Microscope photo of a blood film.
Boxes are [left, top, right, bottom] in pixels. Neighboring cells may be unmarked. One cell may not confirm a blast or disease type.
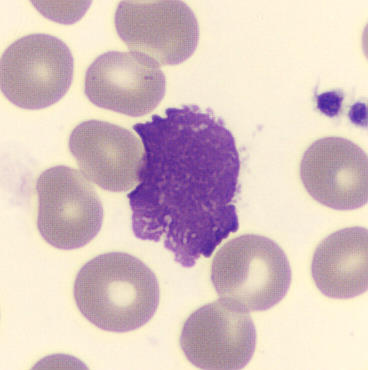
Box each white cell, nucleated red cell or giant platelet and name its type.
Lysed cell: [127, 103, 245, 267]